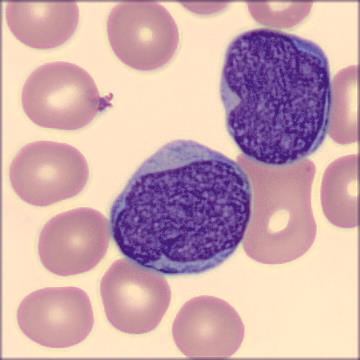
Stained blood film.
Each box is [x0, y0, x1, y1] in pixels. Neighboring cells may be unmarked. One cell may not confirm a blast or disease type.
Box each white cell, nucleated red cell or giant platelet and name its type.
Undifferentiated blast: [108, 137, 251, 278]
Undifferentiated blast: [218, 28, 330, 165]